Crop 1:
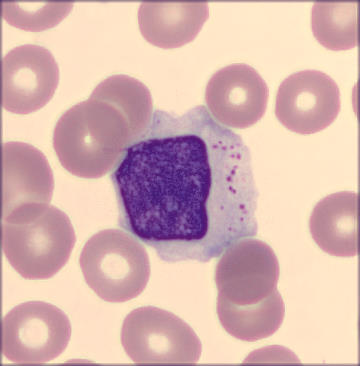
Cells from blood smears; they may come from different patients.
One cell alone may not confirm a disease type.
Large granular lymphocyte.
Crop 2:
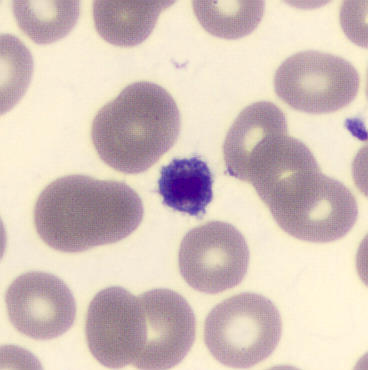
Giant platelet.